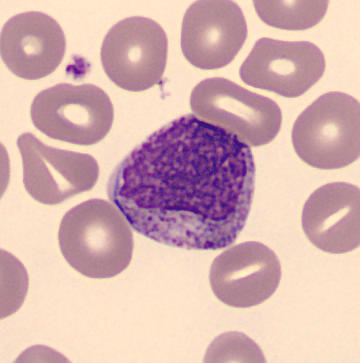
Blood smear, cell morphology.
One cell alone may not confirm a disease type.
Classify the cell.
This is a myelocyte.